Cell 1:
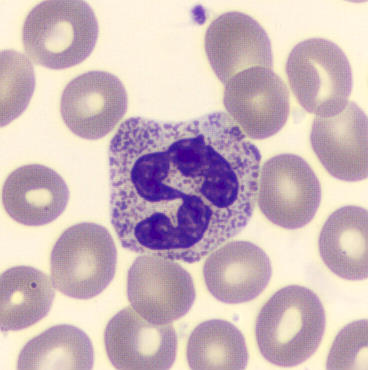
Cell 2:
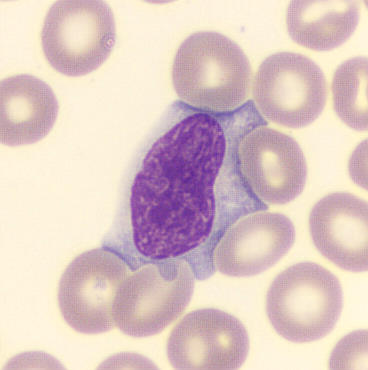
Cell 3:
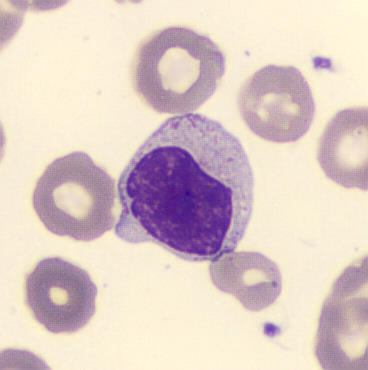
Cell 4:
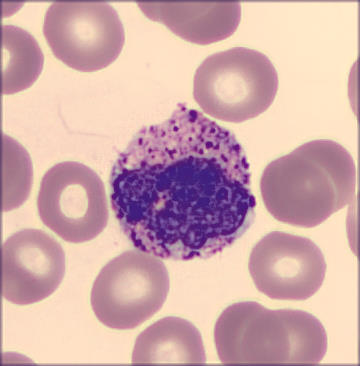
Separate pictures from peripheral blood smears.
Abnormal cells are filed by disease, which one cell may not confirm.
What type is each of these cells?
Cell 1: neutrophil
Cell 2: hyperbasophilic/activated lymphocyte
Cell 3: large granular lymphocyte
Cell 4: basophil